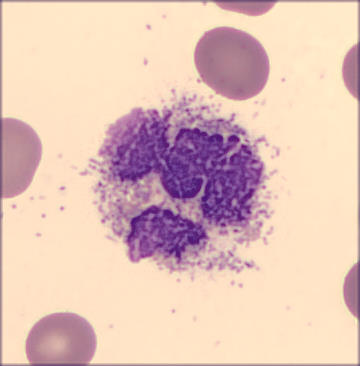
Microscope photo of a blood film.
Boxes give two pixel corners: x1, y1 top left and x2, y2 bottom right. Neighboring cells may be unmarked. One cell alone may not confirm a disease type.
Lysed cell: x1=91 y1=91 x2=271 y2=285